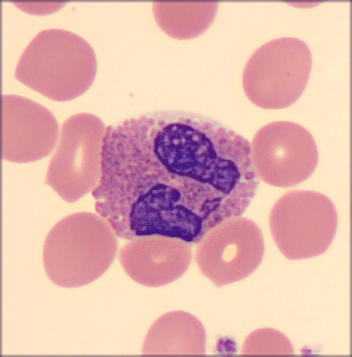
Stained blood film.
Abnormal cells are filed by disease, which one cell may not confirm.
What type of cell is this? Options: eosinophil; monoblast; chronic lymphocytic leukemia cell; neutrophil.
This is an eosinophil.